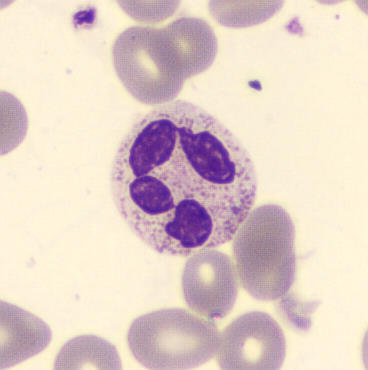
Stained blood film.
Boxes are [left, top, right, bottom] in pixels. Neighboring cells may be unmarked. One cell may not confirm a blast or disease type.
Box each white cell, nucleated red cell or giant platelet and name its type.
Neutrophil: [108, 100, 258, 259]